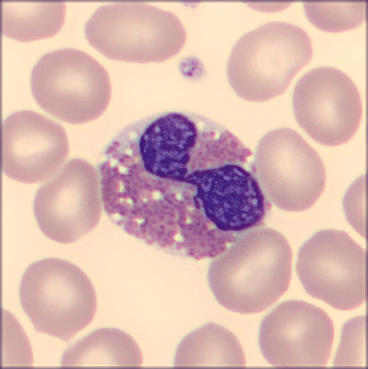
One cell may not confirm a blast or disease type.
Blood smear, cell morphology.
The cell is an eosinophil.